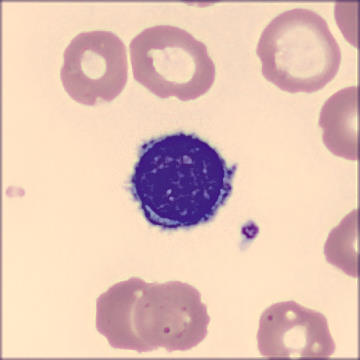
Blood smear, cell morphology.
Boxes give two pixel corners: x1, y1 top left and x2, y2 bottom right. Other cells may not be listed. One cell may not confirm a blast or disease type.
Large granular lymphocyte: x1=127 y1=130 x2=235 y2=233